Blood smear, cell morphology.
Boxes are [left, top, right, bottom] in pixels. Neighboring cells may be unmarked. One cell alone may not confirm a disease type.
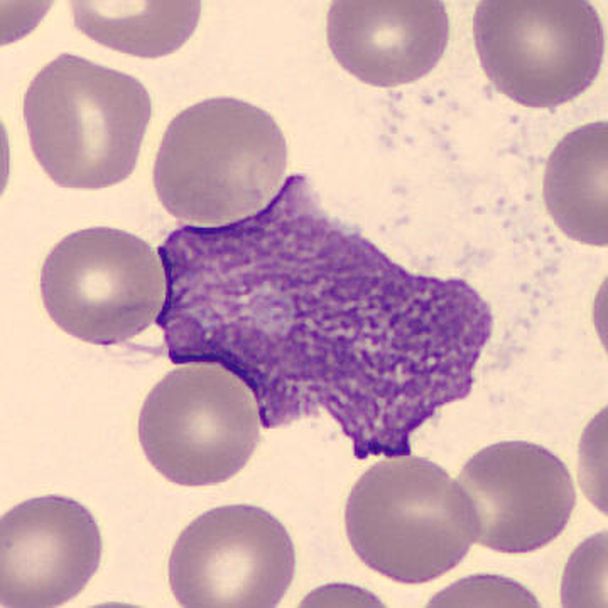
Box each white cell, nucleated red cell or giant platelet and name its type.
Lysed cell: [155, 173, 497, 464]